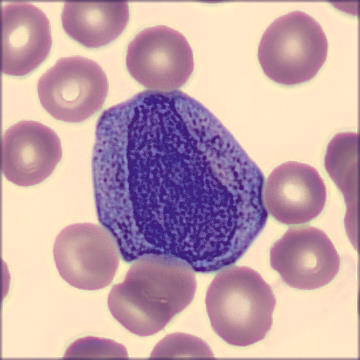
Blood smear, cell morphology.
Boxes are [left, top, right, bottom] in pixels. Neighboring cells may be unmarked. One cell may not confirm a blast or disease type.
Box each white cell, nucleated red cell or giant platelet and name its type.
Acute promyelocytic leukemia (AML-M3) cell: [89, 87, 264, 277]